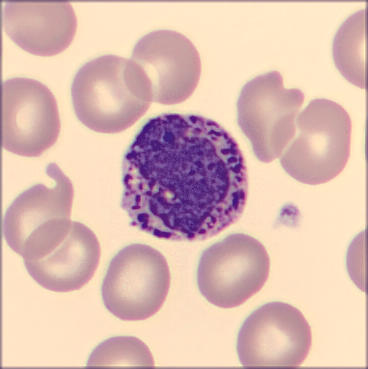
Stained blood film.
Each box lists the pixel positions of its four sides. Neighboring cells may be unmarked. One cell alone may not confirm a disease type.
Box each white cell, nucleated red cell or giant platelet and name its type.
Basophil: left=118, top=110, right=249, bottom=242